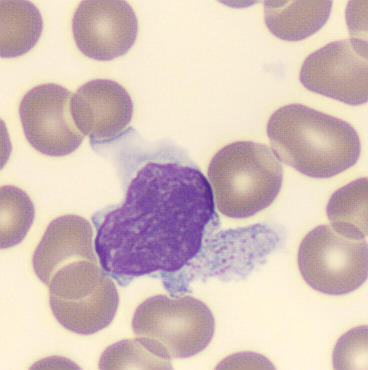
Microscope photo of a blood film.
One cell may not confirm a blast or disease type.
Large granular lymphocyte.